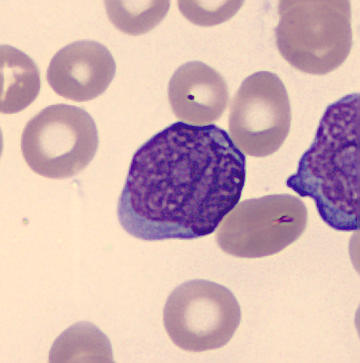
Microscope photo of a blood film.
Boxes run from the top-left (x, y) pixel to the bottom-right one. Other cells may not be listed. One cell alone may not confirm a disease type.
(115, 118) to (248, 242): lymphoblast